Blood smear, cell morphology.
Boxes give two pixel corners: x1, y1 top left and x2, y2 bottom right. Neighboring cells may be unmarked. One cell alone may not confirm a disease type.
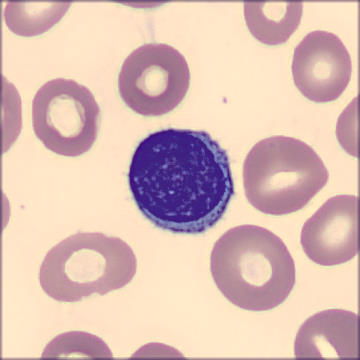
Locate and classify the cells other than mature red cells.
Lymphocyte: x1=126 y1=126 x2=235 y2=235